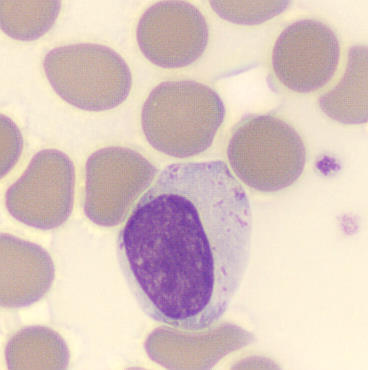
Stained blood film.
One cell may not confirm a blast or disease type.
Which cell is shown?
The cell is a large granular lymphocyte.